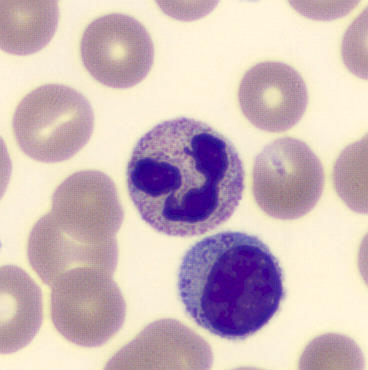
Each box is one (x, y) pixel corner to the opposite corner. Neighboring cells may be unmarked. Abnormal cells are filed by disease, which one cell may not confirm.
Stained blood film.
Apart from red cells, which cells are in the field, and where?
Neutrophil: (125, 113) to (247, 240)
Lymphocyte: (174, 227) to (287, 341)